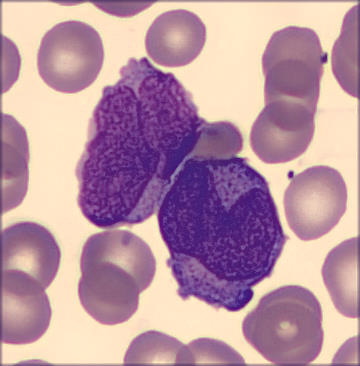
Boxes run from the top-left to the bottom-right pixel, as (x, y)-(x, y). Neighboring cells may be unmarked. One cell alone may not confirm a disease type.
Stained blood film.
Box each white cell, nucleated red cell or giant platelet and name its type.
Acute promyelocytic leukemia (AML-M3) cell: (72, 56)-(204, 228)
Acute promyelocytic leukemia (AML-M3) cell: (157, 128)-(287, 315)